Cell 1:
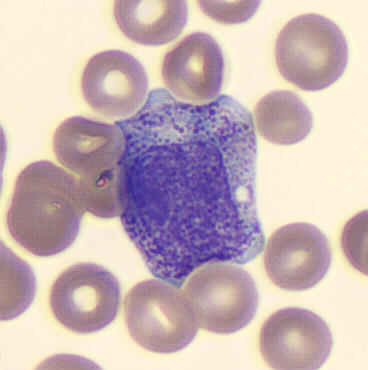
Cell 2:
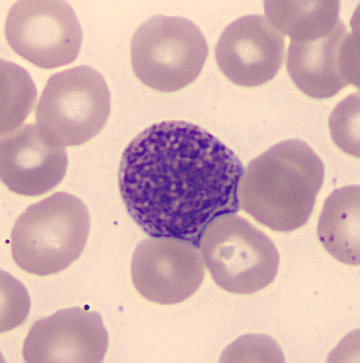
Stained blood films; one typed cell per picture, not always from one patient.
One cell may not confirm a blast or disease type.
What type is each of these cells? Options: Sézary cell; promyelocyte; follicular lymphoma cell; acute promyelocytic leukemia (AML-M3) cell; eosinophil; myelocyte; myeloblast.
Cell 1: promyelocyte
Cell 2: myelocyte